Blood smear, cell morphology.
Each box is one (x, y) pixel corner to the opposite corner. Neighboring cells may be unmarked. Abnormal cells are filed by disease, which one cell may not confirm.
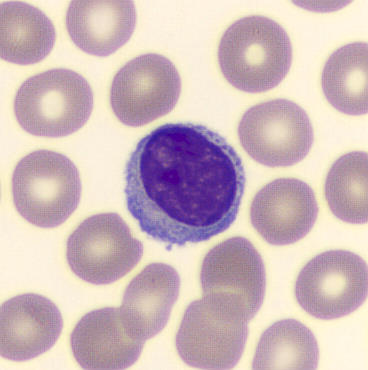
Lymphocyte: (121, 118) to (248, 247)